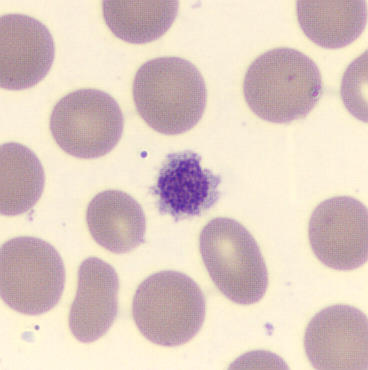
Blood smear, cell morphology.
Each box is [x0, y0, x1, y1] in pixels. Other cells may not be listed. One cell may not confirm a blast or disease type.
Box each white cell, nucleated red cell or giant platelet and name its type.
Giant platelet: [152, 149, 221, 222]